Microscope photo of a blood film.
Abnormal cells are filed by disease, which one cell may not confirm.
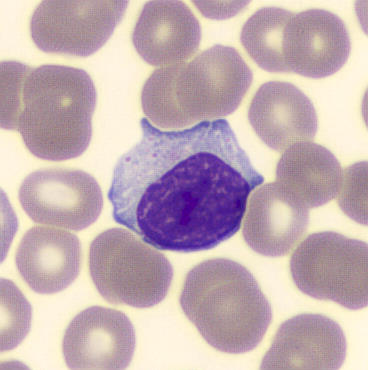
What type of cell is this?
The cell is a hyperbasophilic/activated lymphocyte.